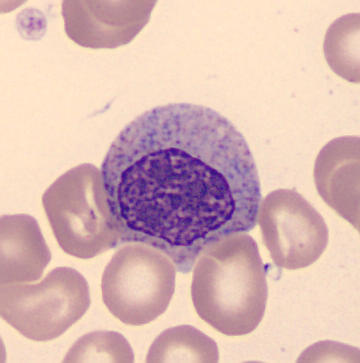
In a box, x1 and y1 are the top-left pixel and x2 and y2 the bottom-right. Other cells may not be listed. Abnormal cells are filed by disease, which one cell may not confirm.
Blood smear, cell morphology.
x1=97 y1=101 x2=261 y2=272: myelocyte